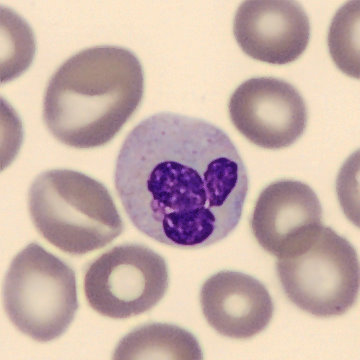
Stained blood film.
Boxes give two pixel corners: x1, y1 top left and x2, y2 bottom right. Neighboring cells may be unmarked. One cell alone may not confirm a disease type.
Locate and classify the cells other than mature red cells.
Neutrophil: x1=113 y1=111 x2=251 y2=251